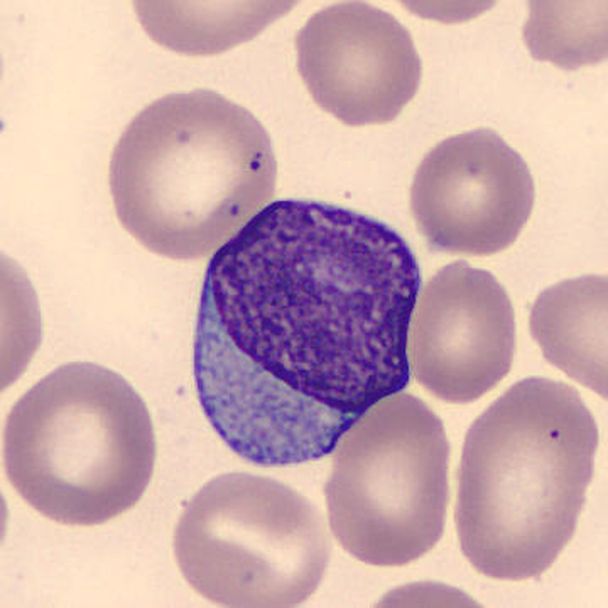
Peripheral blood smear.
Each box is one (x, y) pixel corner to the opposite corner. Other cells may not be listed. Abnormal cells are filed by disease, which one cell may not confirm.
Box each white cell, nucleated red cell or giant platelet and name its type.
Myeloblast: (190, 195) to (425, 467)